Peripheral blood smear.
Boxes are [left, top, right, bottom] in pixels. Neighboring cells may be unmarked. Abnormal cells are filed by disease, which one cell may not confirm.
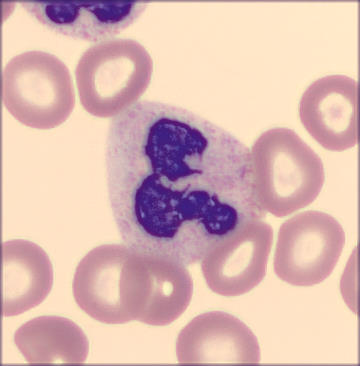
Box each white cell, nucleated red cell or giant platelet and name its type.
Neutrophil: [102, 100, 258, 268]